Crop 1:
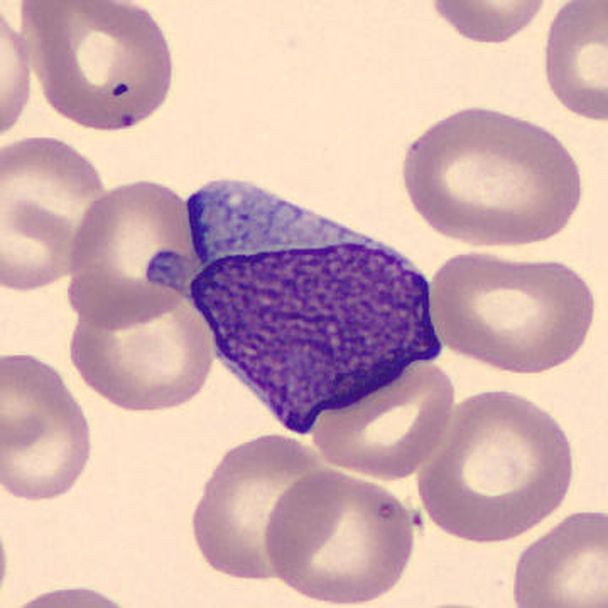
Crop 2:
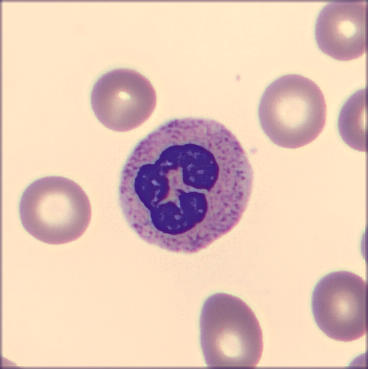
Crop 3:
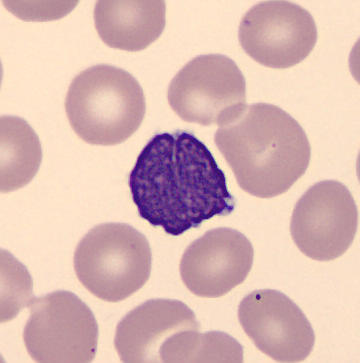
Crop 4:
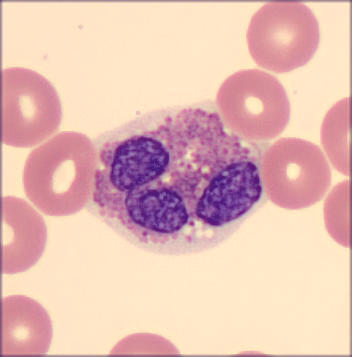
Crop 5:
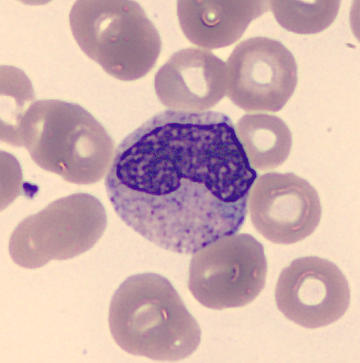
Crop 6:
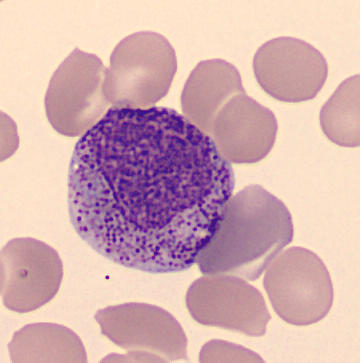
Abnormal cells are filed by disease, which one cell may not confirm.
Stained blood films; one typed cell per picture, not always from one patient.
Crop 1: myeloblast
Crop 2: neutrophil
Crop 3: follicular lymphoma cell
Crop 4: eosinophil
Crop 5: metamyelocyte
Crop 6: myelocyte